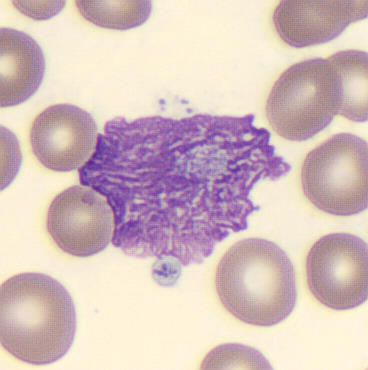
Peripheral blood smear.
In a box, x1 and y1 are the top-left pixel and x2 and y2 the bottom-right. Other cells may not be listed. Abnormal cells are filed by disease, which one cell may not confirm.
Lysed cell: x1=74 y1=90 x2=290 y2=287